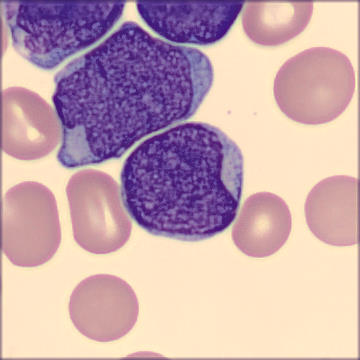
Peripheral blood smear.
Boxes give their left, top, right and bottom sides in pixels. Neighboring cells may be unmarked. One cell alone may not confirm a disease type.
left=36, top=28, right=211, bottom=158: undifferentiated blast
left=119, top=120, right=246, bottom=243: undifferentiated blast